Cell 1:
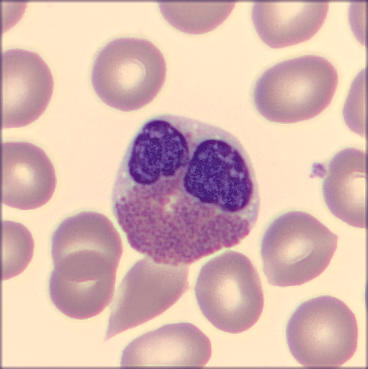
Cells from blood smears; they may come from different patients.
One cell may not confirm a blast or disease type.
Eosinophil.
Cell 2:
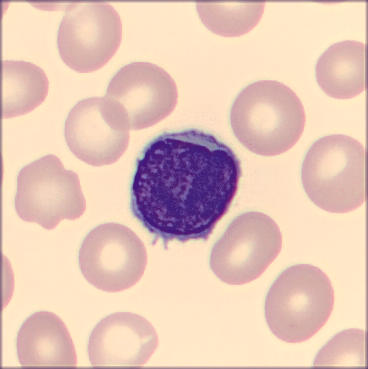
Sézary cell.
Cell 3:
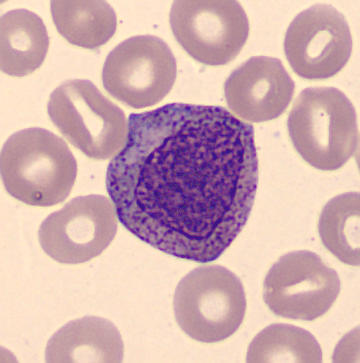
Promyelocyte.
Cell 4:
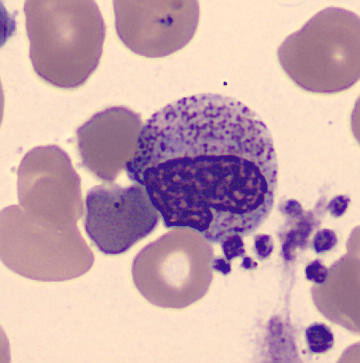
Metamyelocyte.
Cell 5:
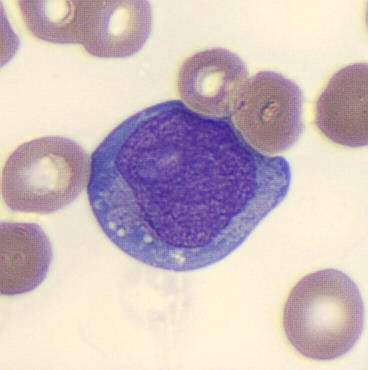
Myeloblast.
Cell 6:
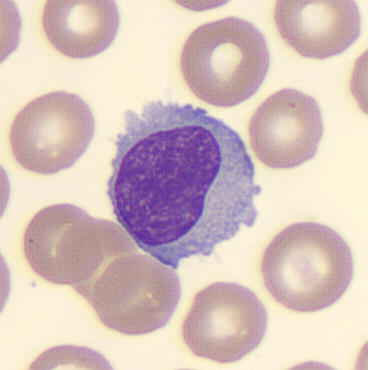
Marginal zone lymphoma cell.
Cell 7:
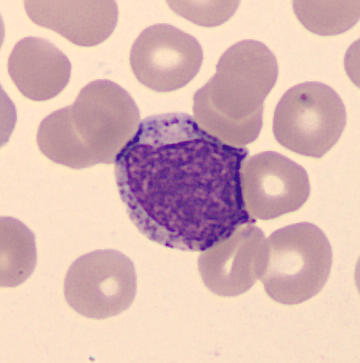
Myelocyte.
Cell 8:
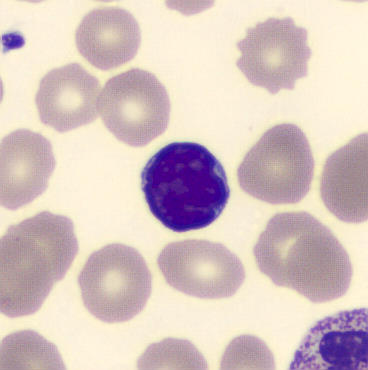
Chronic lymphocytic leukemia cell.